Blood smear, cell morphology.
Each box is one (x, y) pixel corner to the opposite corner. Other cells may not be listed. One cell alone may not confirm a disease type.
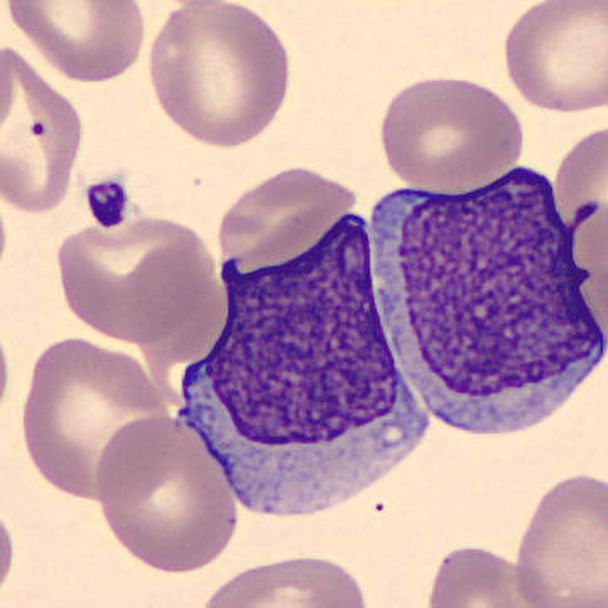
Myeloblast: (178, 194) to (468, 517)
Myeloblast: (370, 163) to (604, 435)